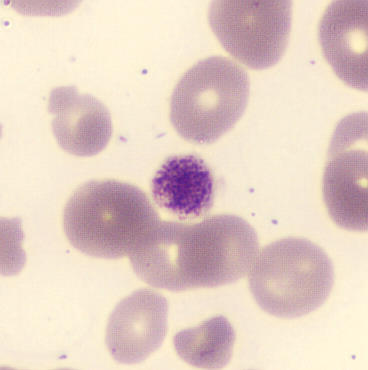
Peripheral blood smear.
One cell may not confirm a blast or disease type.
The cell is a giant platelet.